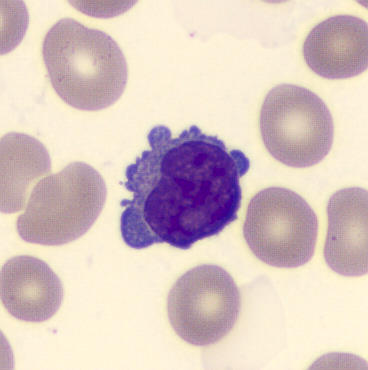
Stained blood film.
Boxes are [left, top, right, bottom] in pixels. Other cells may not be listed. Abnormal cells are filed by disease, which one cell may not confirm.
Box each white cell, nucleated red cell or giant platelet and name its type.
Lymphocyte: [116, 122, 250, 252]